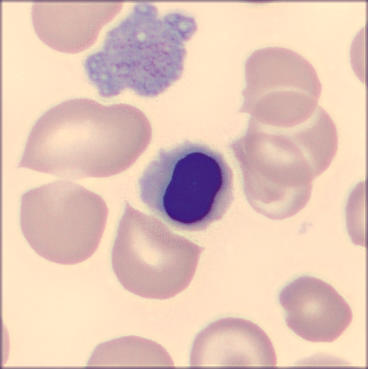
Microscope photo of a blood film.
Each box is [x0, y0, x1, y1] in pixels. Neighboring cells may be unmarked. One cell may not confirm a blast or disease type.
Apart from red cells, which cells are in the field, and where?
Erythroblast: [137, 140, 235, 229]